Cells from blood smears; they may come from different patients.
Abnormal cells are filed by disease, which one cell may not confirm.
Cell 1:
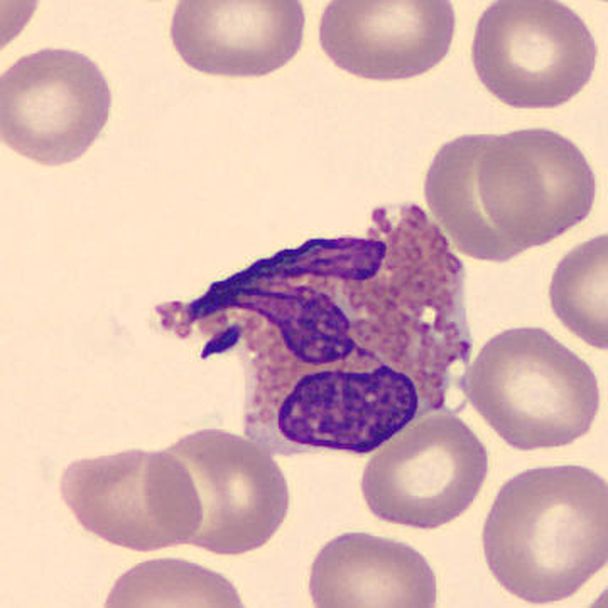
Eosinophil.
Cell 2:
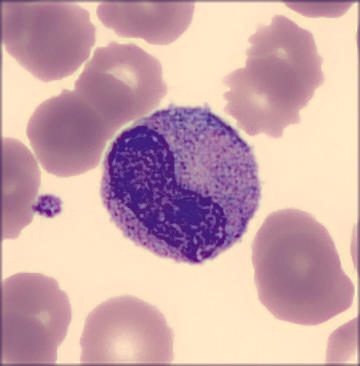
Metamyelocyte.